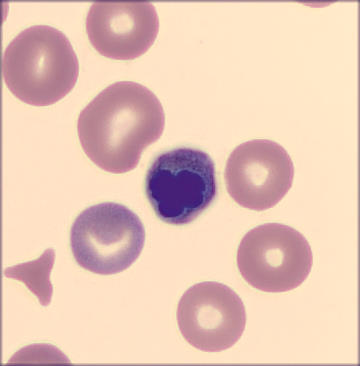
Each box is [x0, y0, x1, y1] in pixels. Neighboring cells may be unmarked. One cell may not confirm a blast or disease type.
Peripheral blood smear.
[144, 146, 219, 225]: erythroblast